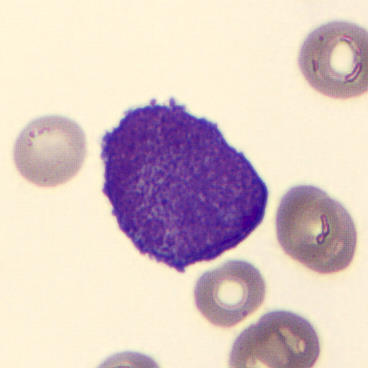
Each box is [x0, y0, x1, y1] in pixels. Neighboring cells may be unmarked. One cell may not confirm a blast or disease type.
Stained blood film.
Acute promyelocytic leukemia (AML-M3) cell: [97, 97, 271, 274]